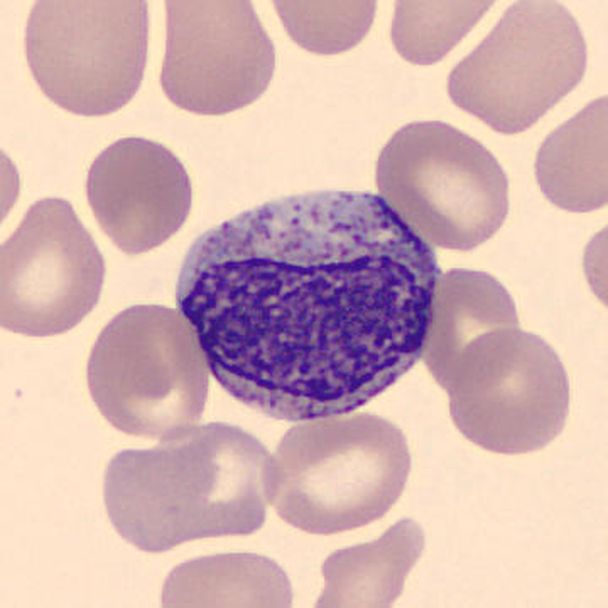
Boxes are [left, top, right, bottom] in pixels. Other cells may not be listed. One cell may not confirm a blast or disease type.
Microscope photo of a blood film.
Metamyelocyte: [174, 188, 442, 425]